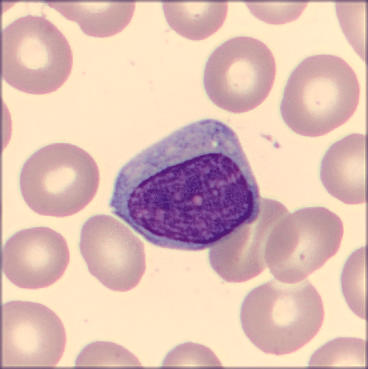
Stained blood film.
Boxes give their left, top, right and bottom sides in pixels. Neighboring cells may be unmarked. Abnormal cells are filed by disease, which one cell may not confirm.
left=114, top=123, right=266, bottom=258: hyperbasophilic/activated lymphocyte